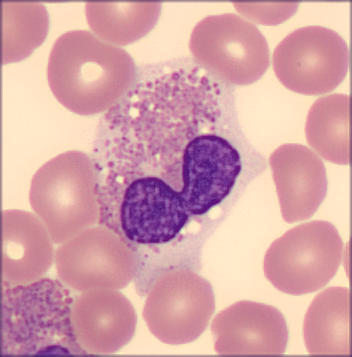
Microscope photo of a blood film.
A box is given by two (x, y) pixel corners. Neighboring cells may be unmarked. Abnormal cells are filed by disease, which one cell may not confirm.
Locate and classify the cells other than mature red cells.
Eosinophil: (1, 275)-(89, 356)
Eosinophil: (91, 50)-(263, 299)